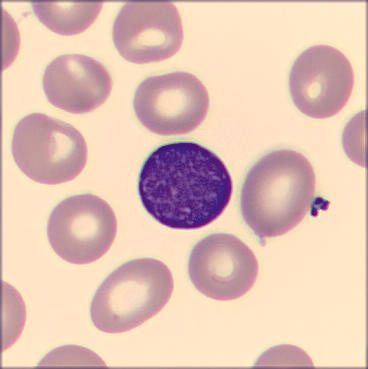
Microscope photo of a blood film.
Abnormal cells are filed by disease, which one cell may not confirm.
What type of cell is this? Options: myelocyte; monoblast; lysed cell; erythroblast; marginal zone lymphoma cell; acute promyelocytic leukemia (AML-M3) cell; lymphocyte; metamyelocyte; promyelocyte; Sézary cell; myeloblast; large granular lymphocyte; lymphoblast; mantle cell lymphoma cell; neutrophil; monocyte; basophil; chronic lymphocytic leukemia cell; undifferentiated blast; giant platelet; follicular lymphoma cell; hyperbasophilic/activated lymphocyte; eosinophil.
This is a lymphoblast.